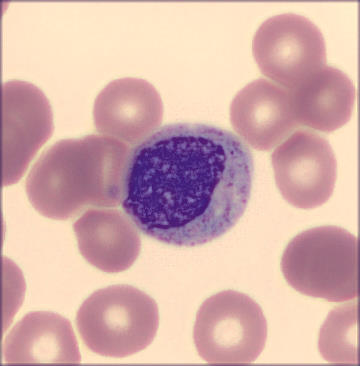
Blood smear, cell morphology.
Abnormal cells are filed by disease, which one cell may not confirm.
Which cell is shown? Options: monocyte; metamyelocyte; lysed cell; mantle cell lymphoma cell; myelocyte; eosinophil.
The cell is a myelocyte.